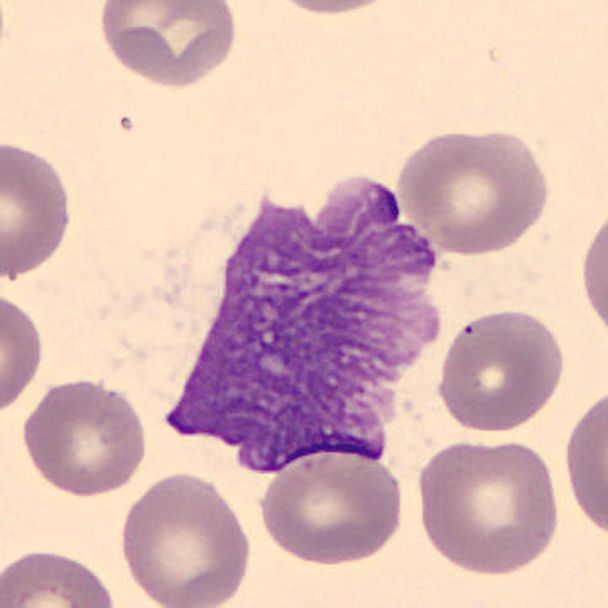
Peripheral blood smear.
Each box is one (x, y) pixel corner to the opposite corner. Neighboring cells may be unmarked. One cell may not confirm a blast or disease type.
(165, 177) to (442, 476): lysed cell